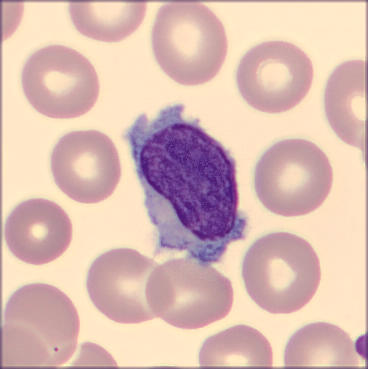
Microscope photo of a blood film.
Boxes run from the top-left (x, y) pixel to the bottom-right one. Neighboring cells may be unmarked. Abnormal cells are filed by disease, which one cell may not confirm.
Chronic lymphocytic leukemia cell: (128, 102) to (244, 265)